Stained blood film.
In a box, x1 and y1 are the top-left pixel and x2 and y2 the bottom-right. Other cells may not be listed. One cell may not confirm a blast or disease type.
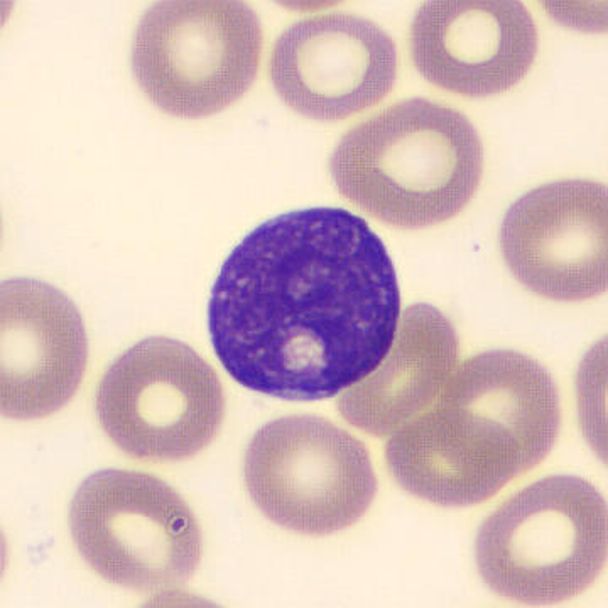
Undifferentiated blast: x1=205 y1=201 x2=404 y2=406